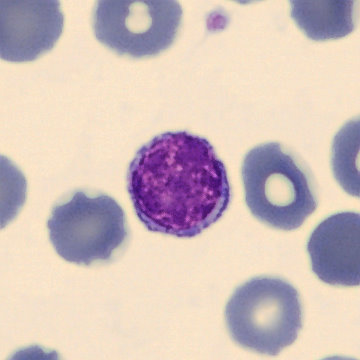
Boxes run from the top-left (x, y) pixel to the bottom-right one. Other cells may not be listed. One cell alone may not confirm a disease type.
Blood smear, cell morphology.
Chronic lymphocytic leukemia cell: (125, 129) to (234, 240)